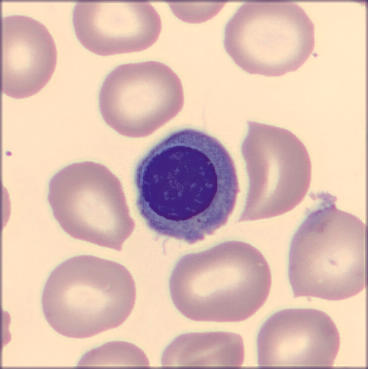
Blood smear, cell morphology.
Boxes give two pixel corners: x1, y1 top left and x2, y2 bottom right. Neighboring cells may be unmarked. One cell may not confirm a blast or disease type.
x1=133 y1=124 x2=239 y2=243: erythroblast